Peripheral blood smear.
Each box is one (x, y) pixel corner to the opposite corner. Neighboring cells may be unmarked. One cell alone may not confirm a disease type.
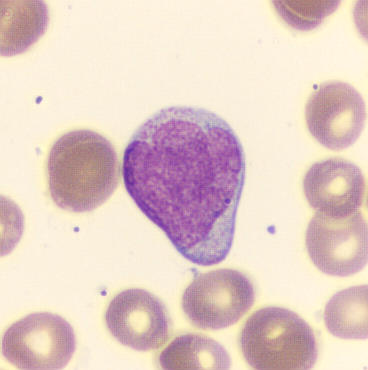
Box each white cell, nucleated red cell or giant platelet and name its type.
Acute promyelocytic leukemia (AML-M3) cell: (118, 99) to (249, 269)